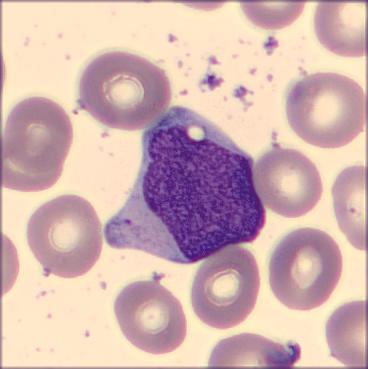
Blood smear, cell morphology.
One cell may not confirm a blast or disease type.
Myeloblast.